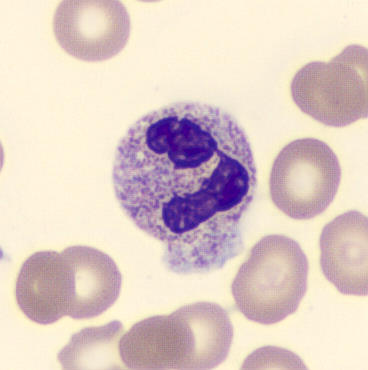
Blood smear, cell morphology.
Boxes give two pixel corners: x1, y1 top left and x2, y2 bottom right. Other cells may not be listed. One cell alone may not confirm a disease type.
x1=109 y1=98 x2=260 y2=277: neutrophil